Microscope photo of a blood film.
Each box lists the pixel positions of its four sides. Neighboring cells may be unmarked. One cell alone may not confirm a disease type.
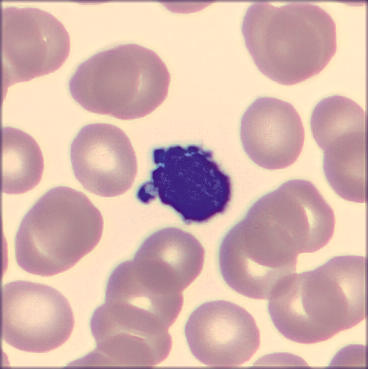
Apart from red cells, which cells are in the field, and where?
Lymphocyte: left=144, top=141, right=233, bottom=222